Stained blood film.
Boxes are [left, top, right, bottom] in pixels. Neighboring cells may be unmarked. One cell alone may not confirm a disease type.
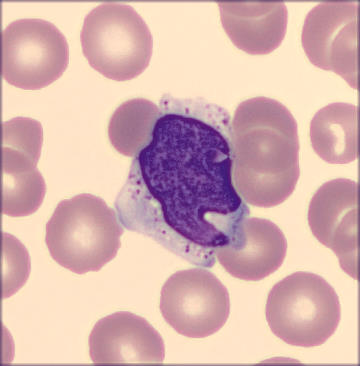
[115, 95, 251, 266]: large granular lymphocyte